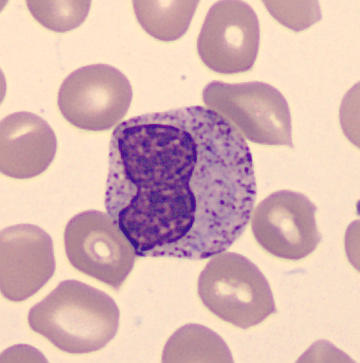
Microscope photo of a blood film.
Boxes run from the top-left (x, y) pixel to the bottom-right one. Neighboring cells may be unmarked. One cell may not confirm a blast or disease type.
Metamyelocyte: (104, 101) to (255, 259)